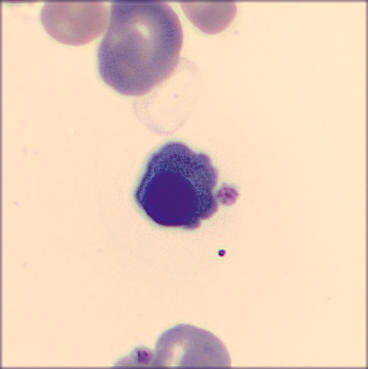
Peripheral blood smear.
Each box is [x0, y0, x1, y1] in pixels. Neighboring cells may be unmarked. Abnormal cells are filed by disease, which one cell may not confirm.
Erythroblast: [132, 138, 219, 231]